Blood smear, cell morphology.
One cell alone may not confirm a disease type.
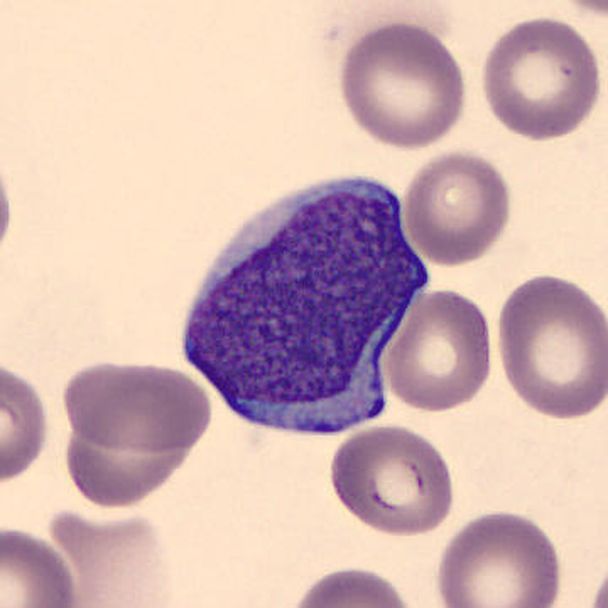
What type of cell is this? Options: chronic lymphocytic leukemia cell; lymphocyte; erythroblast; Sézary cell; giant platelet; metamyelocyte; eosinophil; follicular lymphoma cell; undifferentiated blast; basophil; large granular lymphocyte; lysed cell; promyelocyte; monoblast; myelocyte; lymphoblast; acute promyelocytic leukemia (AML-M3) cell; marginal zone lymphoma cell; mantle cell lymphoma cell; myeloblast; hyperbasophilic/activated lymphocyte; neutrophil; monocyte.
The cell is a myeloblast.